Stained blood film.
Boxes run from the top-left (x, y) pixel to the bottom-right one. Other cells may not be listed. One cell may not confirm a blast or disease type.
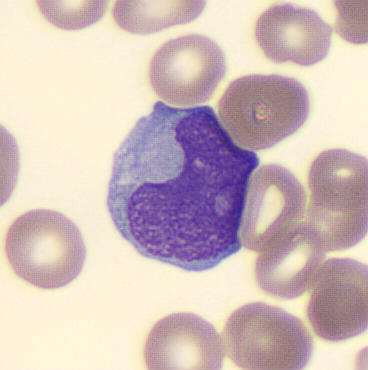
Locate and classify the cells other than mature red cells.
Undifferentiated blast: (101, 95) to (262, 277)